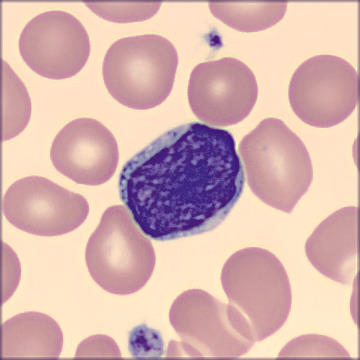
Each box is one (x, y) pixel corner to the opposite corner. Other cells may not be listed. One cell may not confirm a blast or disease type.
Peripheral blood smear.
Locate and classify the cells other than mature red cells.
Chronic lymphocytic leukemia cell: (119, 120) to (245, 242)